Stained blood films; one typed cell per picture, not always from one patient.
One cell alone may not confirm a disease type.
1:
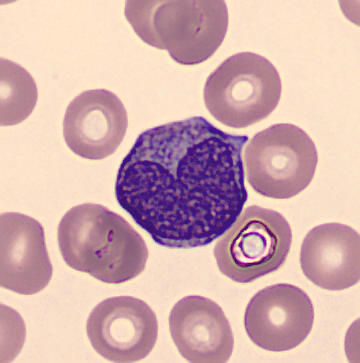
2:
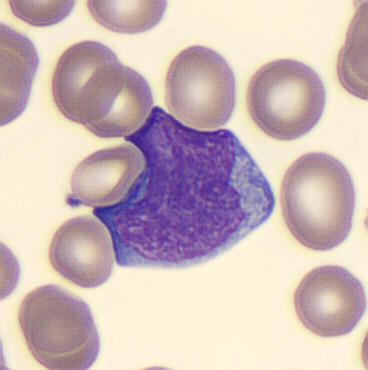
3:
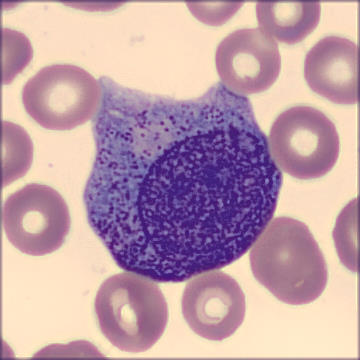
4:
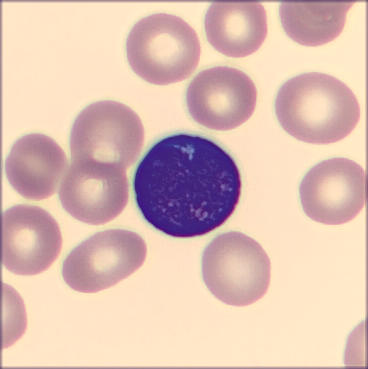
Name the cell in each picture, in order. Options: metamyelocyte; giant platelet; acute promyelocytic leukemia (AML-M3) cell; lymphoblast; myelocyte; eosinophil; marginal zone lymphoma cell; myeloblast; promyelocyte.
1: metamyelocyte
2: myeloblast
3: promyelocyte
4: lymphoblast